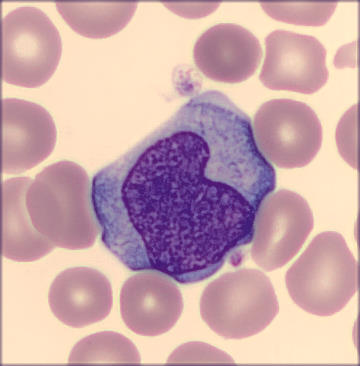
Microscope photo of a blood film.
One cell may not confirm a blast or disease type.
Hyperbasophilic/activated lymphocyte.